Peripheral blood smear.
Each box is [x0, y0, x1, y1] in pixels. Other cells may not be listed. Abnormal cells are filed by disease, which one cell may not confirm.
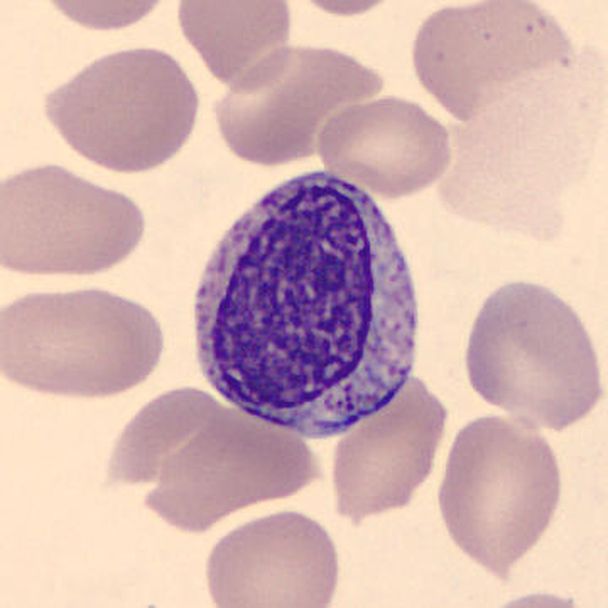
Myelocyte: [190, 169, 424, 440]